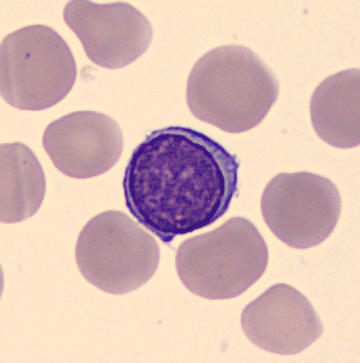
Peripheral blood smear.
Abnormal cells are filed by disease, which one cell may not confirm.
The cell is a chronic lymphocytic leukemia cell.